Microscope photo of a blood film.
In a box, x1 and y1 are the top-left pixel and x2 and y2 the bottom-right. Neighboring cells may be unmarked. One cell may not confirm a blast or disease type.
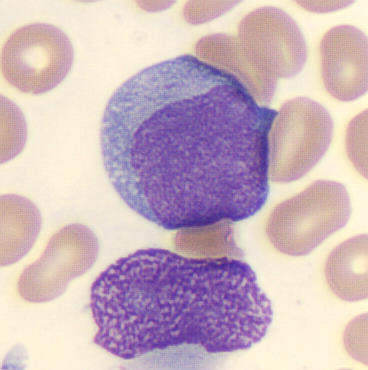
x1=85 y1=235 x2=276 y2=369: myeloblast
x1=96 y1=51 x2=277 y2=236: myeloblast